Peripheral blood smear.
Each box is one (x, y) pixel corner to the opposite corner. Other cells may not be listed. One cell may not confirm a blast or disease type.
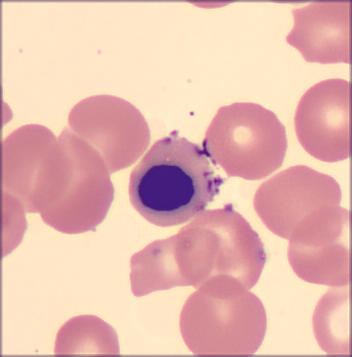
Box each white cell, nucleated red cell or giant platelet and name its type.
Erythroblast: (128, 132) to (217, 228)